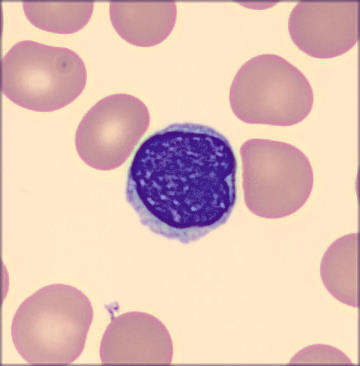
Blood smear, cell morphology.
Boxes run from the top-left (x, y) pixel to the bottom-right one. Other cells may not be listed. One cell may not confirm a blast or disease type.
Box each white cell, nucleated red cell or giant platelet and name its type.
Follicular lymphoma cell: (124, 120) to (238, 244)